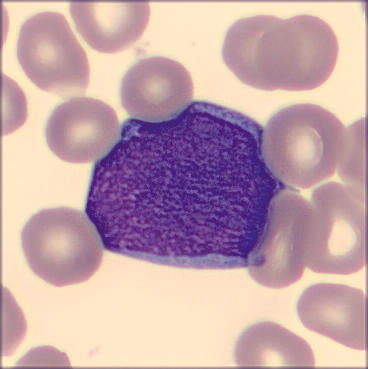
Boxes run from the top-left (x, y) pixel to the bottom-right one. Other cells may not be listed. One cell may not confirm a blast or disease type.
Stained blood film.
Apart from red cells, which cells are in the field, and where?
Myeloblast: (82, 99) to (279, 272)